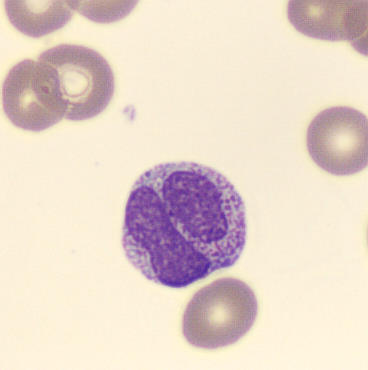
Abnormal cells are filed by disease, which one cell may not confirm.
Microscope photo of a blood film.
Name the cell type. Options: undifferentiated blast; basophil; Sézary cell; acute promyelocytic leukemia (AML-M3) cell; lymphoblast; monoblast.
The cell is a basophil.